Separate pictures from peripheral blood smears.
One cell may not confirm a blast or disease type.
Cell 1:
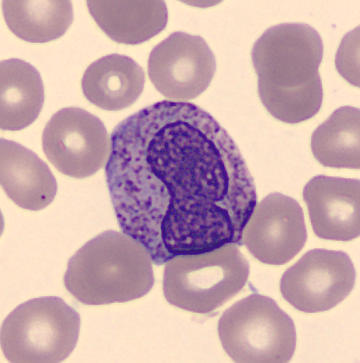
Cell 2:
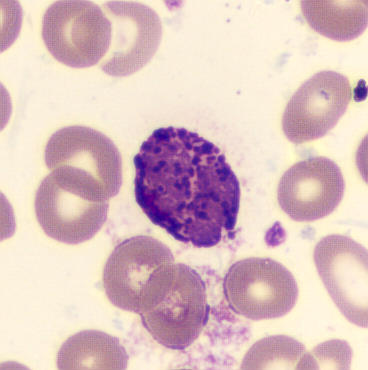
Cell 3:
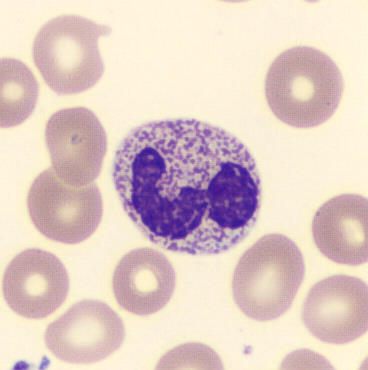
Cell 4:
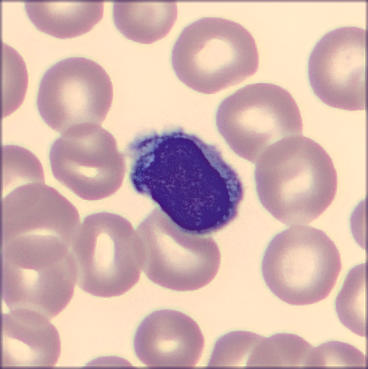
Cell 1: metamyelocyte
Cell 2: basophil
Cell 3: neutrophil
Cell 4: lymphocyte